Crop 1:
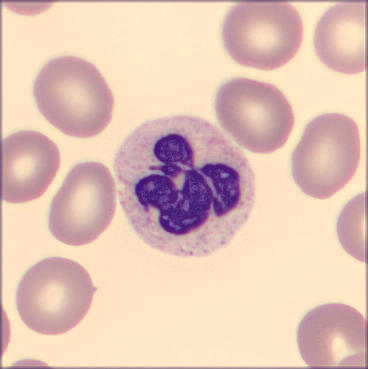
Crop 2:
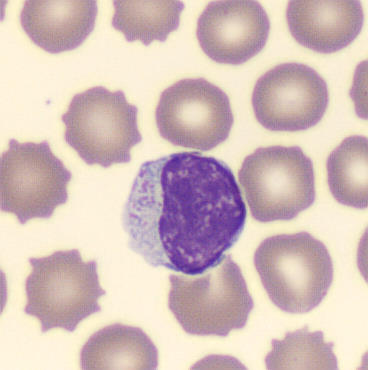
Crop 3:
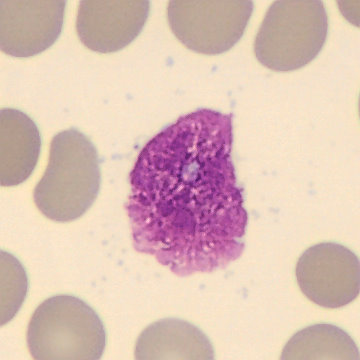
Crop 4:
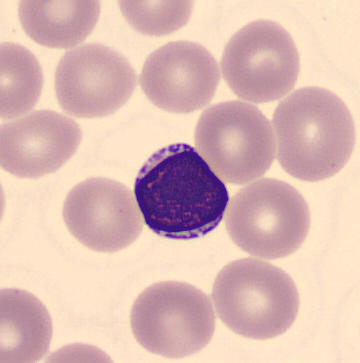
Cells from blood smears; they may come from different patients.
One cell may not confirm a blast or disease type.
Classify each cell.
Crop 1: neutrophil
Crop 2: large granular lymphocyte
Crop 3: lysed cell
Crop 4: chronic lymphocytic leukemia cell